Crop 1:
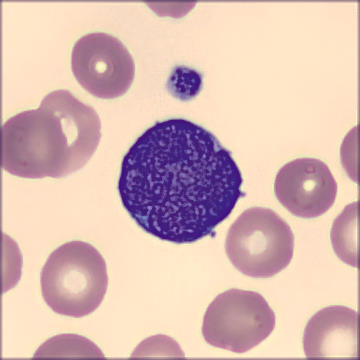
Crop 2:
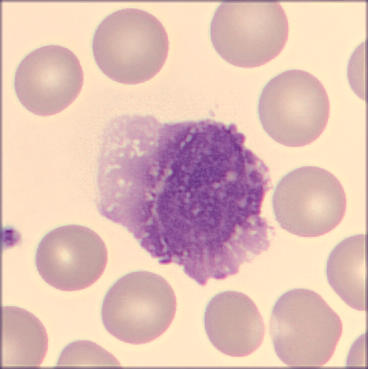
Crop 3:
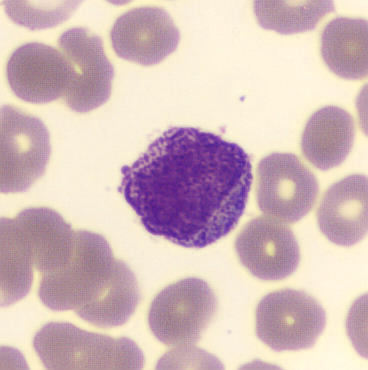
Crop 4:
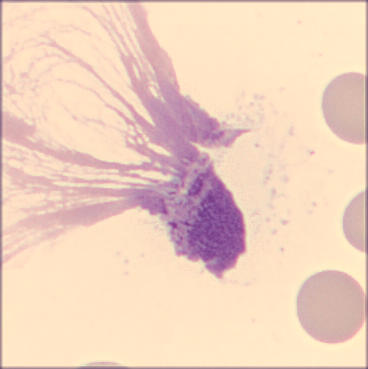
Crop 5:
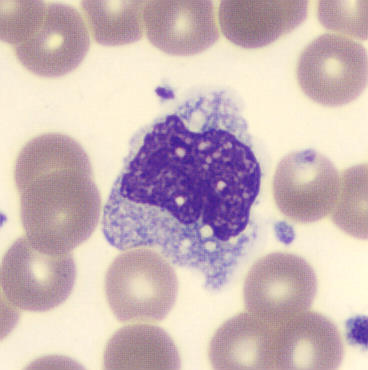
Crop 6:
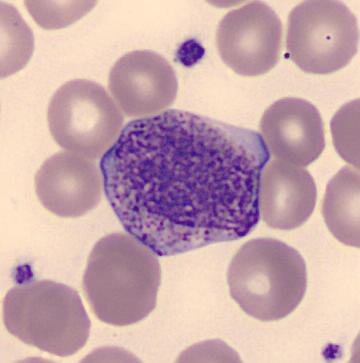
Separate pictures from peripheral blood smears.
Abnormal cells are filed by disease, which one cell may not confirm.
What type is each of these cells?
Crop 1: undifferentiated blast
Crop 2: lysed cell
Crop 3: acute promyelocytic leukemia (AML-M3) cell
Crop 4: lysed cell
Crop 5: monocyte
Crop 6: myelocyte